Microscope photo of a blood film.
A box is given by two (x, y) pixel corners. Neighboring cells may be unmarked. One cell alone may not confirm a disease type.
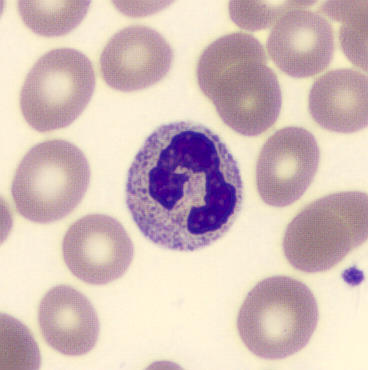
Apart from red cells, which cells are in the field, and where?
Neutrophil: (122, 119)-(245, 253)